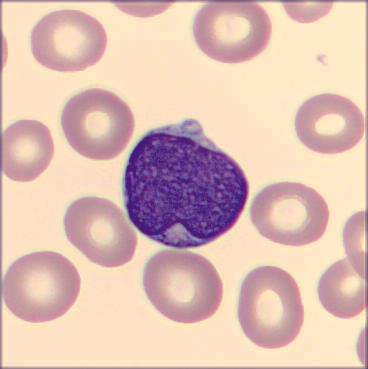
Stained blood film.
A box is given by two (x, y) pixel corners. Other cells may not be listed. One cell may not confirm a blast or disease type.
Lymphoblast: (119, 118)-(249, 248)